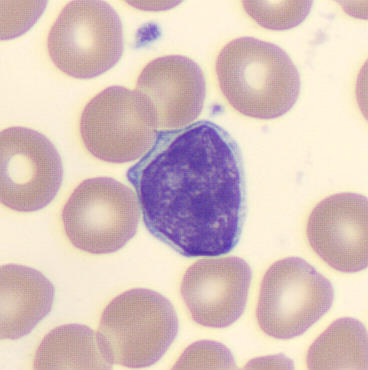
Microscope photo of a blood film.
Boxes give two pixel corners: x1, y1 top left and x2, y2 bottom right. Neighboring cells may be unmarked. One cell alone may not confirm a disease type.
x1=127 y1=120 x2=251 y2=261: chronic lymphocytic leukemia cell